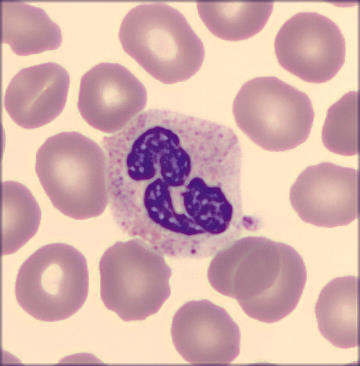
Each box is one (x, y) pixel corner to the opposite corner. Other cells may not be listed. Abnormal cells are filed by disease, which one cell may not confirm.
Stained blood film.
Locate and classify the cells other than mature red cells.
Neutrophil: (102, 106) to (241, 260)